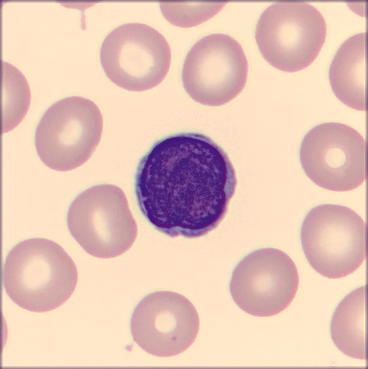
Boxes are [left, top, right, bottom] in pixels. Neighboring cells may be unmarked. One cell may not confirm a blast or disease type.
Peripheral blood smear.
Sézary cell: [132, 130, 236, 239]